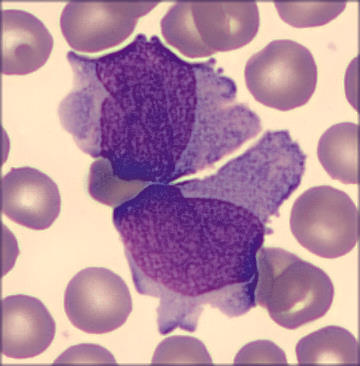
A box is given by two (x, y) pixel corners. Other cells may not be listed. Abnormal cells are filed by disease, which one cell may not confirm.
Peripheral blood smear.
(60, 33)-(244, 194): acute promyelocytic leukemia (AML-M3) cell